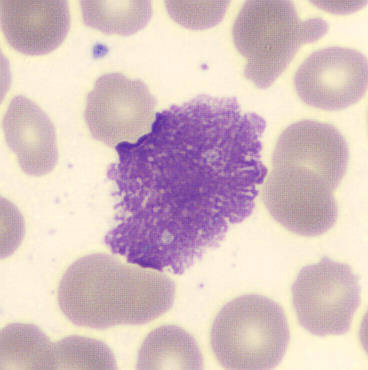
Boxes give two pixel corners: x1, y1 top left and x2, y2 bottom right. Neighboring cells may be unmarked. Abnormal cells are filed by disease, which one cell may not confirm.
Microscope photo of a blood film.
Lysed cell: x1=101 y1=91 x2=268 y2=277